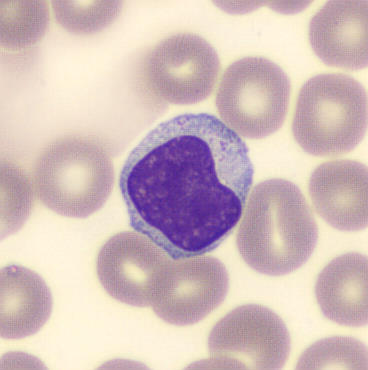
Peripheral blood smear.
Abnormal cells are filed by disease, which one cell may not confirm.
This is a large granular lymphocyte.